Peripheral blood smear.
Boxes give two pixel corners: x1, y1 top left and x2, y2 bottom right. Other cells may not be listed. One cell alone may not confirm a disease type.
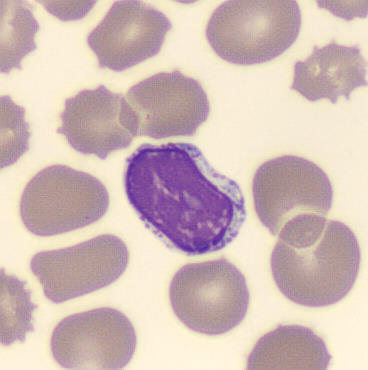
Large granular lymphocyte: x1=123 y1=137 x2=247 y2=259